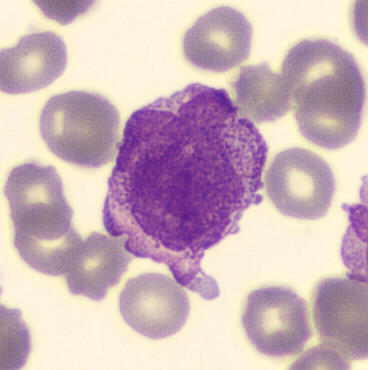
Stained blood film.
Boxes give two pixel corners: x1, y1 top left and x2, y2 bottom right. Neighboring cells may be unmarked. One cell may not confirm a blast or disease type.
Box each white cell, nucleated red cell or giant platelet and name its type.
Acute promyelocytic leukemia (AML-M3) cell: x1=103 y1=82 x2=268 y2=293